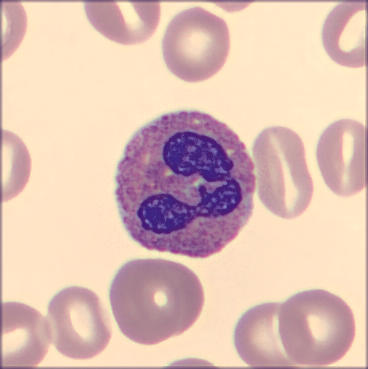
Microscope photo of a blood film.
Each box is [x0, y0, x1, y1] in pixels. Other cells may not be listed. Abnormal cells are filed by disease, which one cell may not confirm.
Eosinophil: [113, 105, 256, 258]